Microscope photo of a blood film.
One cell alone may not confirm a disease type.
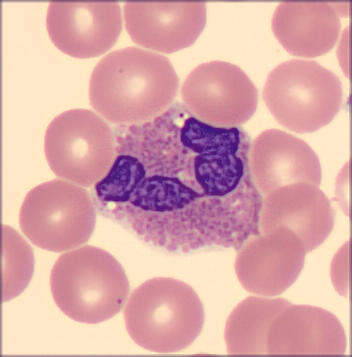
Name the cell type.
Eosinophil.